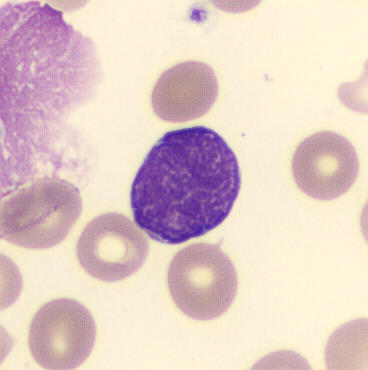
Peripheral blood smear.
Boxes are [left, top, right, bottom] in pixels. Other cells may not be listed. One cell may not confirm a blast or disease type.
[0, 18, 111, 180]: lymphocyte
[127, 123, 244, 247]: mantle cell lymphoma cell